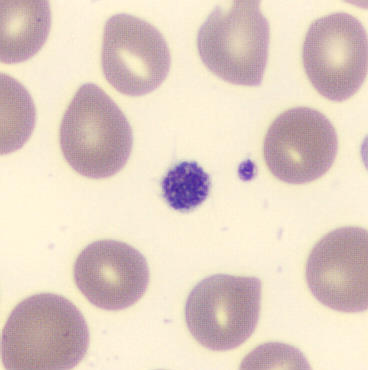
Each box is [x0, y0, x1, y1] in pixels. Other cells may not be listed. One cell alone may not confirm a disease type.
Stained blood film.
Giant platelet: [146, 147, 211, 210]